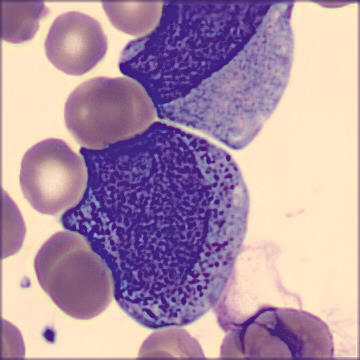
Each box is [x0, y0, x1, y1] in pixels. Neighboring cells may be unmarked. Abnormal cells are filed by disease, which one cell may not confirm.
Peripheral blood smear.
[63, 119, 250, 327]: acute promyelocytic leukemia (AML-M3) cell